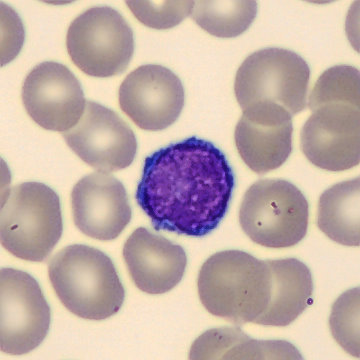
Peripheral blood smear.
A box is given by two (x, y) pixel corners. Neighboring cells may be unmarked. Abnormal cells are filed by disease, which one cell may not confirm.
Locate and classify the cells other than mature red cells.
Lymphocyte: (134, 131)-(236, 239)